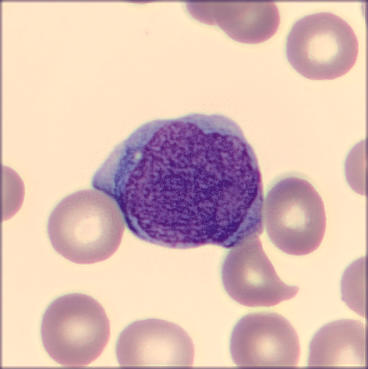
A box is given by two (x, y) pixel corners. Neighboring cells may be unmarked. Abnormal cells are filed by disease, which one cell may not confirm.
Blood smear, cell morphology.
(92, 109)-(264, 250): acute promyelocytic leukemia (AML-M3) cell